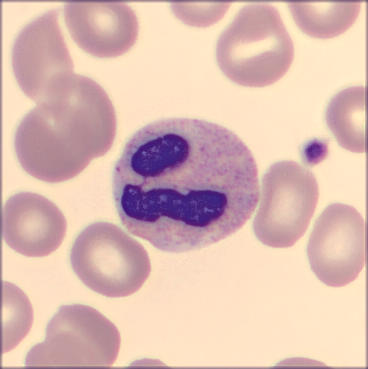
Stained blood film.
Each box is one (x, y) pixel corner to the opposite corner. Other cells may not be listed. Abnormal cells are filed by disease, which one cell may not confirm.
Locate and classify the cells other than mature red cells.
Neutrophil: (110, 116) to (260, 255)